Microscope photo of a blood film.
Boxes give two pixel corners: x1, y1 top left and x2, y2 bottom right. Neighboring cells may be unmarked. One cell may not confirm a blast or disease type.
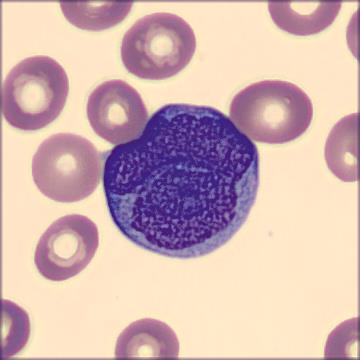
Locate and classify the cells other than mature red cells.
Acute promyelocytic leukemia (AML-M3) cell: x1=100 y1=102 x2=262 y2=261